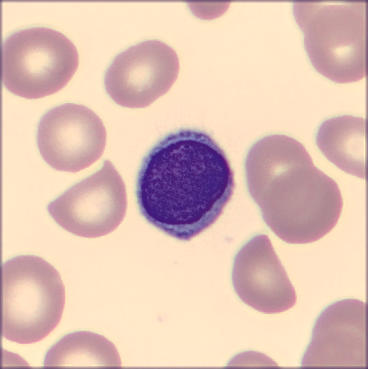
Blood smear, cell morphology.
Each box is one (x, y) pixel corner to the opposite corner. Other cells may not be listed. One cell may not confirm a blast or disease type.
(134, 125) to (234, 240): chronic lymphocytic leukemia cell